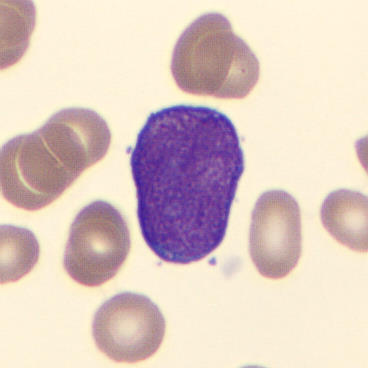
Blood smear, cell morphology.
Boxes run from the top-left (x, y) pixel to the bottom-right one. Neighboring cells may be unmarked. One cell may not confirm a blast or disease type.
Acute promyelocytic leukemia (AML-M3) cell: (126, 99) to (251, 269)